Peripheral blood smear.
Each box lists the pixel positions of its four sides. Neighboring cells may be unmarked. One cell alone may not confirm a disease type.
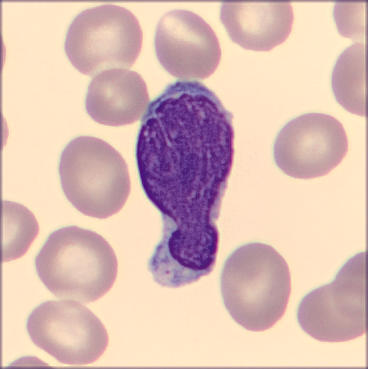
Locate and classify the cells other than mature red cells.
Lymphoblast: left=133, top=75, right=235, bottom=274